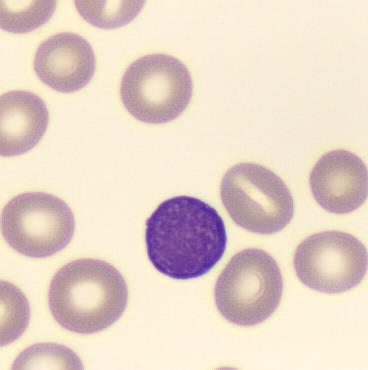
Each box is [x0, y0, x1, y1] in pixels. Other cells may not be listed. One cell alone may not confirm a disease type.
Stained blood film.
Follicular lymphoma cell: [142, 192, 227, 279]